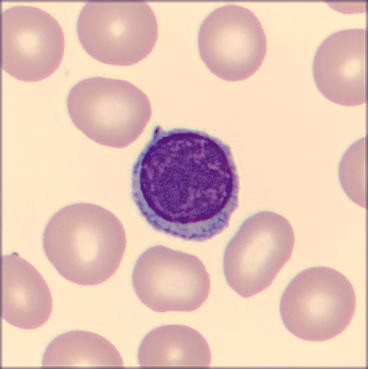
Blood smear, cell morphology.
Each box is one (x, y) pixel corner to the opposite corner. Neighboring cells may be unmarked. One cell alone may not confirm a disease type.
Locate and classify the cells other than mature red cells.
Lymphocyte: (130, 125) to (240, 241)